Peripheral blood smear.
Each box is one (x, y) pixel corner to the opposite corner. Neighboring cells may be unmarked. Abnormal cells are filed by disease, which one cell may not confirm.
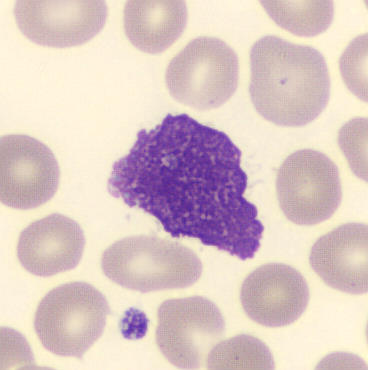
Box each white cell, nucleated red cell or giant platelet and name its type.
Lysed cell: (106, 108) to (261, 257)